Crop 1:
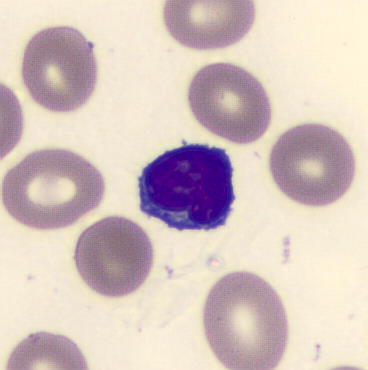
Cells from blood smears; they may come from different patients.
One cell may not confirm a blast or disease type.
Lymphocyte.
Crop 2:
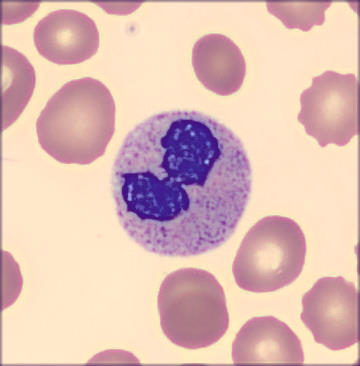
Neutrophil.